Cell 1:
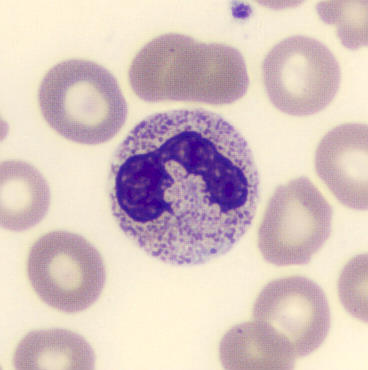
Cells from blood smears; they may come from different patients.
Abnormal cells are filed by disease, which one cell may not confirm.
Neutrophil.
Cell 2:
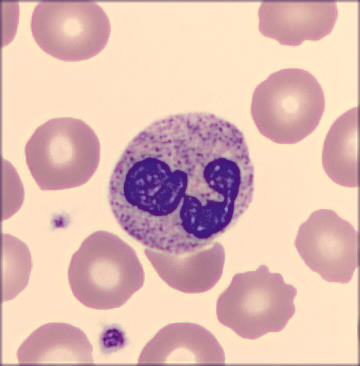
Neutrophil.
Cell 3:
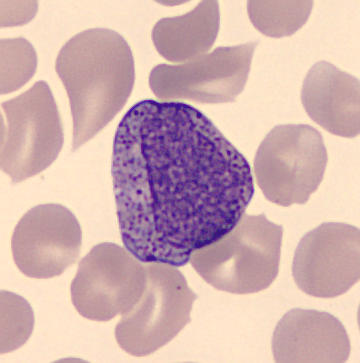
Myelocyte.
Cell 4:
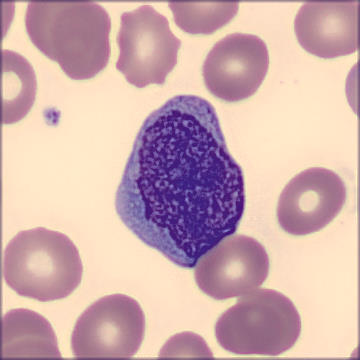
Acute promyelocytic leukemia (AML-M3) cell.
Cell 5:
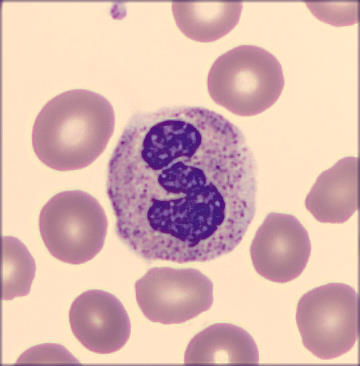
Neutrophil.
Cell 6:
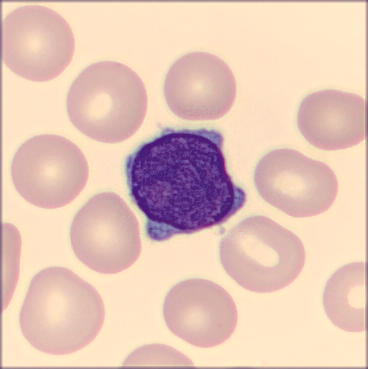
Sézary cell.